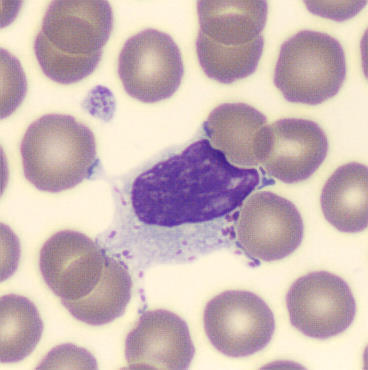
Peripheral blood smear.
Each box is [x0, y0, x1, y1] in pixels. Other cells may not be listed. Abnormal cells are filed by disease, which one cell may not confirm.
Large granular lymphocyte: [109, 136, 259, 268]